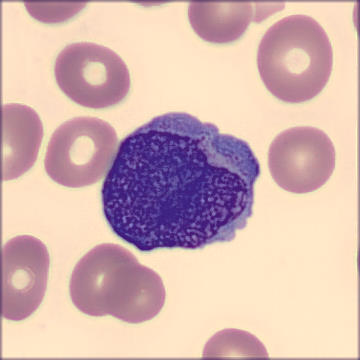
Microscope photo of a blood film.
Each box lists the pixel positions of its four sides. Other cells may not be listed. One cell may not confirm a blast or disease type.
Acute promyelocytic leukemia (AML-M3) cell: left=99, top=111, right=260, bottom=253